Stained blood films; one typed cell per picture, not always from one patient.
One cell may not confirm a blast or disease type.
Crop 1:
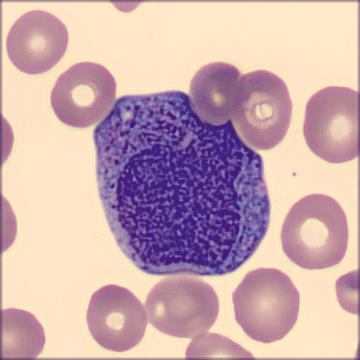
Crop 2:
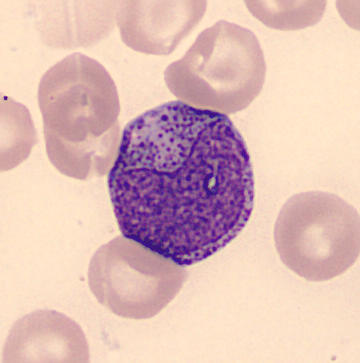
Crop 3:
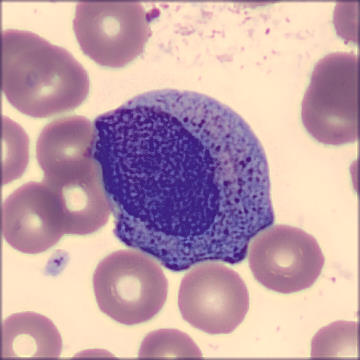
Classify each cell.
Crop 1: acute promyelocytic leukemia (AML-M3) cell
Crop 2: promyelocyte
Crop 3: acute promyelocytic leukemia (AML-M3) cell